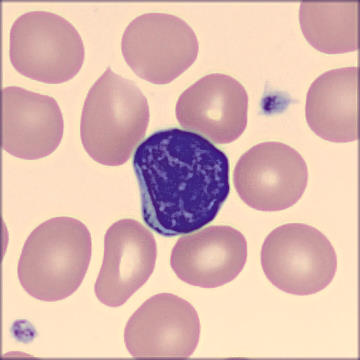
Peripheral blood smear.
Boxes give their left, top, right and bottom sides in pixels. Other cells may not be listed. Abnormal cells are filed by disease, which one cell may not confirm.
Chronic lymphocytic leukemia cell: left=132, top=126, right=231, bottom=237